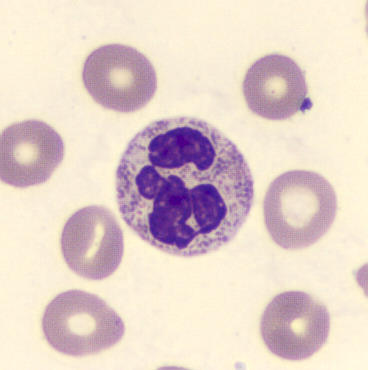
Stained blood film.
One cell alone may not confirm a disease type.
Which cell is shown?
Neutrophil.